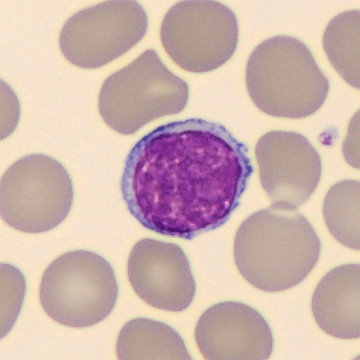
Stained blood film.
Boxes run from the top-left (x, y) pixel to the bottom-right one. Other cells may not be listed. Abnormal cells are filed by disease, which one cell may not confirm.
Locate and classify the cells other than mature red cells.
Chronic lymphocytic leukemia cell: (118, 114) to (255, 242)